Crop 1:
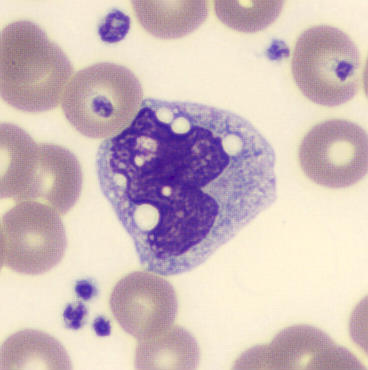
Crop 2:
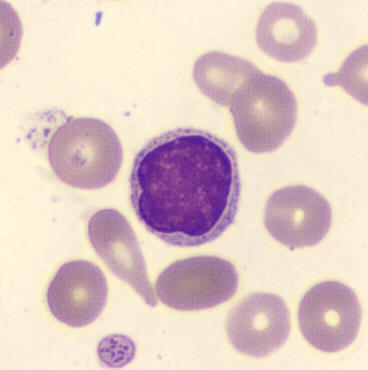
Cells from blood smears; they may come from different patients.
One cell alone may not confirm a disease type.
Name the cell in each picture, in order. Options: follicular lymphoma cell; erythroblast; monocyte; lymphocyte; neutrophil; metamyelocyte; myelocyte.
Crop 1: monocyte
Crop 2: lymphocyte